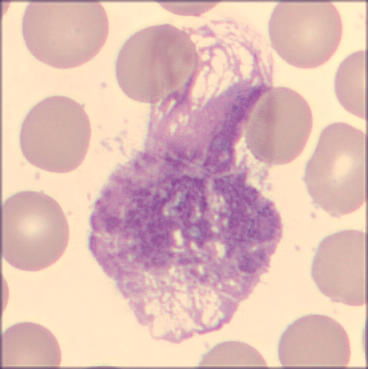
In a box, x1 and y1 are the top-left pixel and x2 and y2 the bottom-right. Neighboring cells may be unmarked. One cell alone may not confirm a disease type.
Blood smear, cell morphology.
Lysed cell: x1=86 y1=130 x2=278 y2=345